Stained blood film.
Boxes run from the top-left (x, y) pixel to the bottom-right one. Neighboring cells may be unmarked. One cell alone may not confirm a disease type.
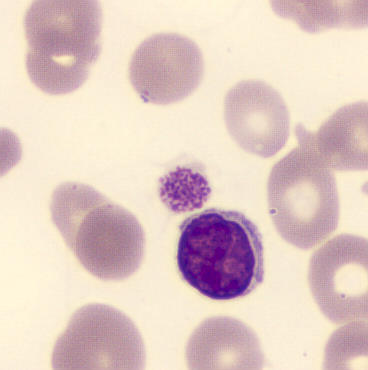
Lymphocyte: (173, 205) to (267, 301)